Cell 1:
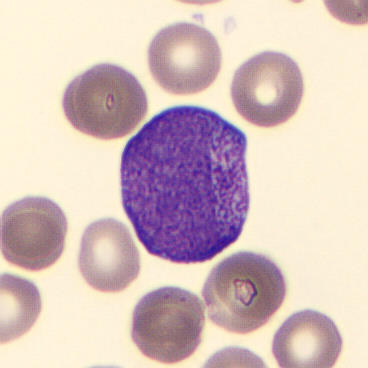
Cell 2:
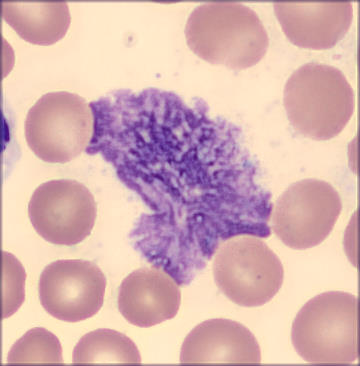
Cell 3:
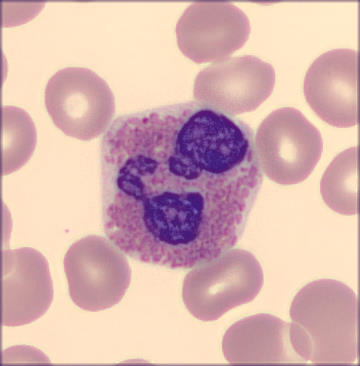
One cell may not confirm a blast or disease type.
Separate pictures from peripheral blood smears.
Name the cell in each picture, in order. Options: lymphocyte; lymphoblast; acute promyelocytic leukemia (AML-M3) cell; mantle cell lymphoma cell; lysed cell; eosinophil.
Cell 1: acute promyelocytic leukemia (AML-M3) cell
Cell 2: lysed cell
Cell 3: eosinophil